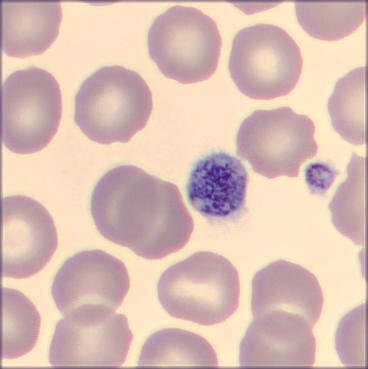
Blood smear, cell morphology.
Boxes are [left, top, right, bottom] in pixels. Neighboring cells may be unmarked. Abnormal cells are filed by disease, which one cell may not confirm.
Giant platelet: [184, 153, 249, 220]